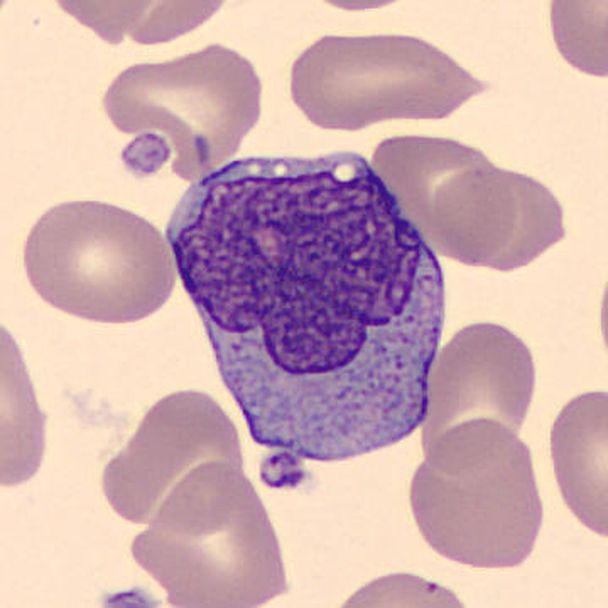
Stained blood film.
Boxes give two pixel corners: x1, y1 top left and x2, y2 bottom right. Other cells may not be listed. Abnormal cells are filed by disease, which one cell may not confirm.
Monocyte: x1=165 y1=146 x2=450 y2=464